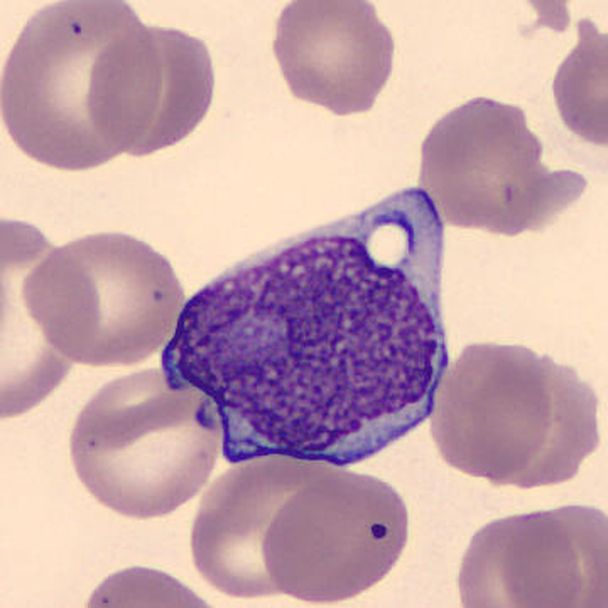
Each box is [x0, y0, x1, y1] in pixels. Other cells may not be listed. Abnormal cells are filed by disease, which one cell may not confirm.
Microscope photo of a blood film.
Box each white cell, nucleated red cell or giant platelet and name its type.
Myeloblast: [163, 187, 447, 473]